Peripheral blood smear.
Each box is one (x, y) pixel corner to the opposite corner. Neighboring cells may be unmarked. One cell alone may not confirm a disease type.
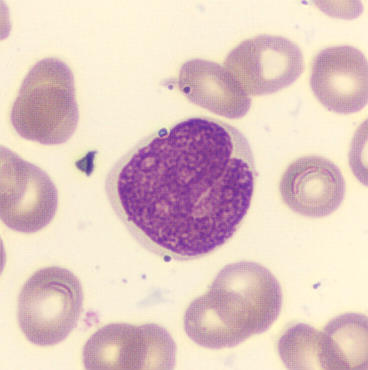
Lymphoblast: (105, 117) to (258, 262)